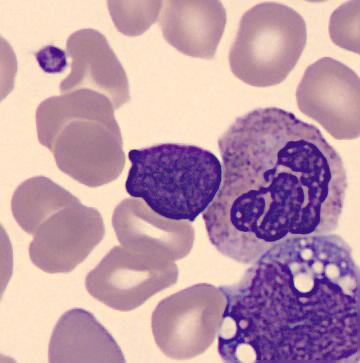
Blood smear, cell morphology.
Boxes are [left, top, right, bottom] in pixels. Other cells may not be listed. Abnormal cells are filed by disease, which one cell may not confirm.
3 cells are marked: follicular lymphoma cell (1), neutrophil (1) and monocyte (1).
Follicular lymphoma cell: [124, 139, 221, 222]
Neutrophil: [192, 97, 351, 253]
Monocyte: [206, 264, 360, 363]